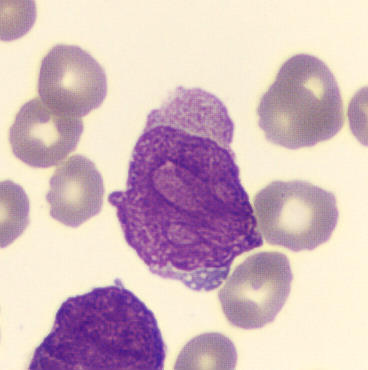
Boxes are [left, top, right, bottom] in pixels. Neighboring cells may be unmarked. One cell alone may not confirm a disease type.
Microscope photo of a blood film.
Acute promyelocytic leukemia (AML-M3) cell: [105, 84, 261, 295]